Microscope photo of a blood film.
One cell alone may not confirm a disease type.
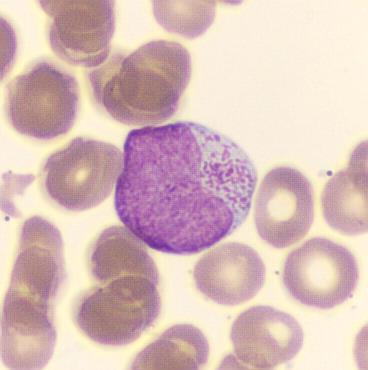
Cell type: acute promyelocytic leukemia (AML-M3) cell.